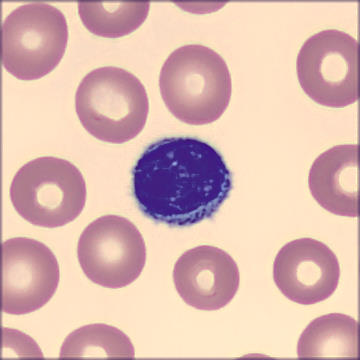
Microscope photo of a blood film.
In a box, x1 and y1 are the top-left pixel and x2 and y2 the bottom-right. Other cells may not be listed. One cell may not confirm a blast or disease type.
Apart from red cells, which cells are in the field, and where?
Chronic lymphocytic leukemia cell: x1=130 y1=132 x2=234 y2=228